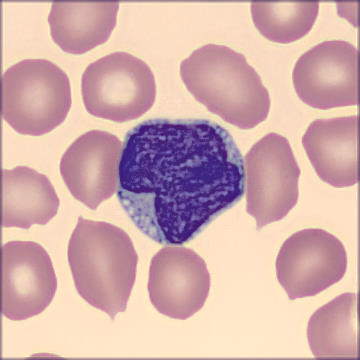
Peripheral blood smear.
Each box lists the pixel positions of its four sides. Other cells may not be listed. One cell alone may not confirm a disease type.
Chronic lymphocytic leukemia cell: left=115, top=115, right=246, bottom=246